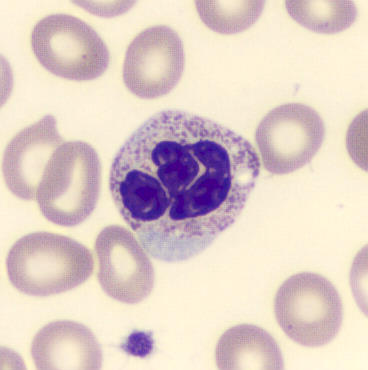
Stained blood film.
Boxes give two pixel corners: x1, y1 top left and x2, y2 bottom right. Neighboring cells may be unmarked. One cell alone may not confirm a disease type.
Neutrophil: x1=106 y1=105 x2=260 y2=262